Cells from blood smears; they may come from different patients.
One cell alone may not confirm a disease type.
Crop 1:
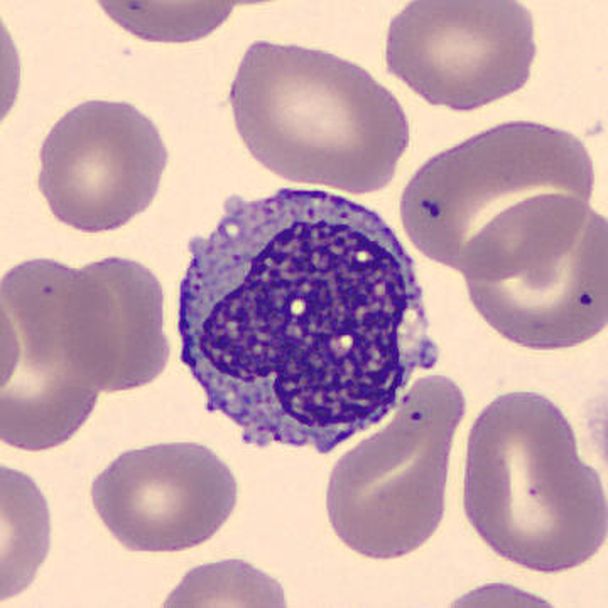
Monocyte.
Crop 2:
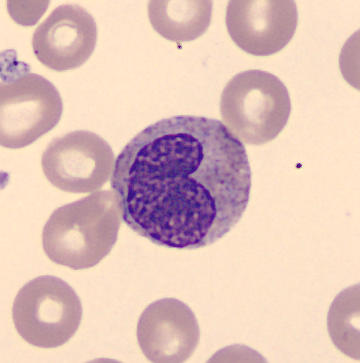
Metamyelocyte.